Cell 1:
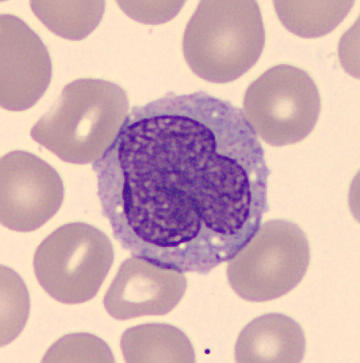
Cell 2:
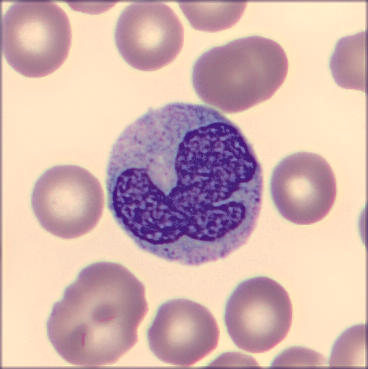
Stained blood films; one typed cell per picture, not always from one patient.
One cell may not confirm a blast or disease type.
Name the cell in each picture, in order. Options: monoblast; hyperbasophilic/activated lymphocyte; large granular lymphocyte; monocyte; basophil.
Cell 1: monoblast
Cell 2: monocyte